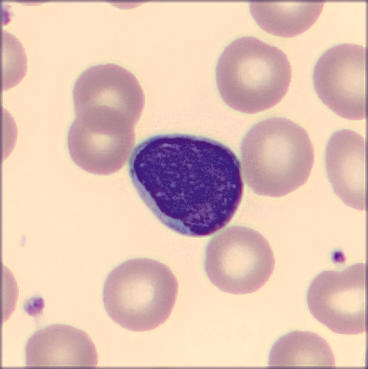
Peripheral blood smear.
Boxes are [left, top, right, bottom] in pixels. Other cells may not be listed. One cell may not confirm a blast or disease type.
[128, 131, 243, 238]: chronic lymphocytic leukemia cell